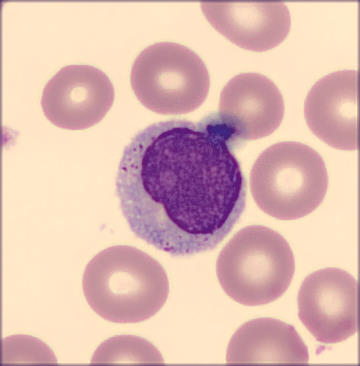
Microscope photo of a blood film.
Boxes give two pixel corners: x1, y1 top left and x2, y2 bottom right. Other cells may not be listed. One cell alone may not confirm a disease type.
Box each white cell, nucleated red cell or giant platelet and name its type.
Large granular lymphocyte: x1=112 y1=117 x2=246 y2=257